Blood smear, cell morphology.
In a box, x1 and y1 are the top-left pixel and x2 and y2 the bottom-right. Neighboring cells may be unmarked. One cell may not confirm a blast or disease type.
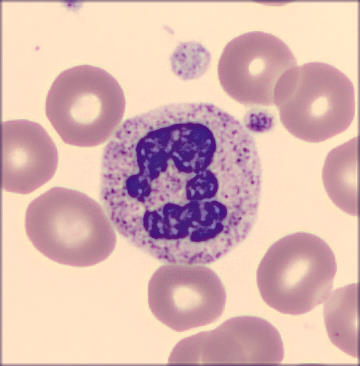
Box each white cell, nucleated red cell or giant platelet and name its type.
Neutrophil: x1=98 y1=99 x2=262 y2=267